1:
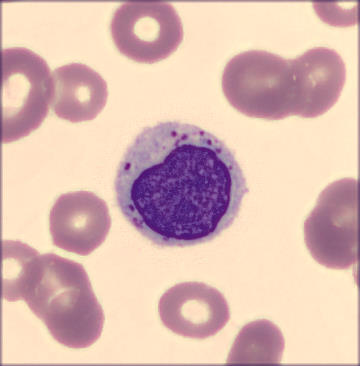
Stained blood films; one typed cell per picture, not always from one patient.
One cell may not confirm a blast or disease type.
Large granular lymphocyte.
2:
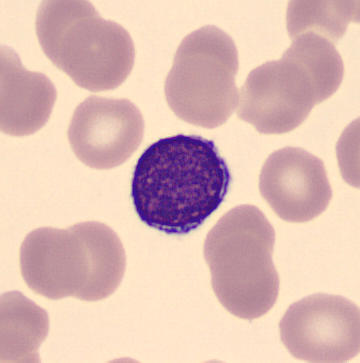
Marginal zone lymphoma cell.
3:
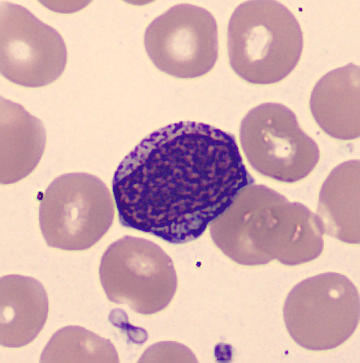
Myelocyte.
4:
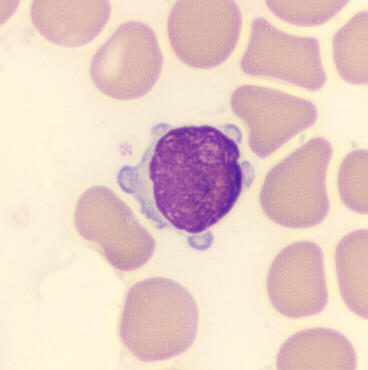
Sézary cell.